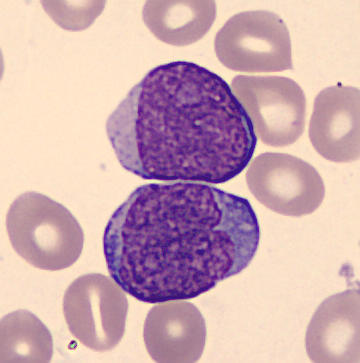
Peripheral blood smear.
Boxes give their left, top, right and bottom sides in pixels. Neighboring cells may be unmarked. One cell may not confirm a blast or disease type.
left=100, top=178, right=260, bottom=305: lymphoblast
left=103, top=59, right=253, bottom=188: lymphoblast